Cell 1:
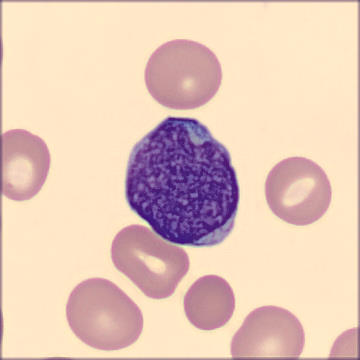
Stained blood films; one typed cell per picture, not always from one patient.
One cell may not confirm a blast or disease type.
Undifferentiated blast.
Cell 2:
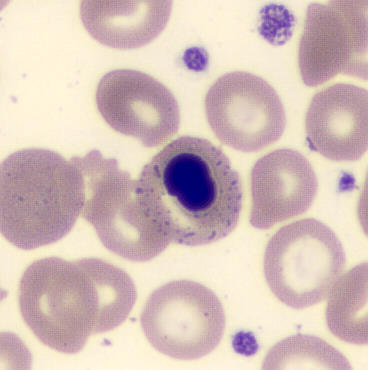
Erythroblast.